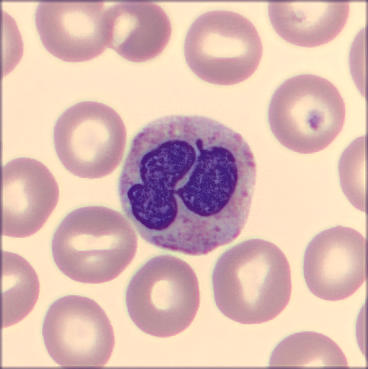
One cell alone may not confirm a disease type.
Peripheral blood smear.
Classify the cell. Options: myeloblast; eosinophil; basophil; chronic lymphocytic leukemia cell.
This is an eosinophil.